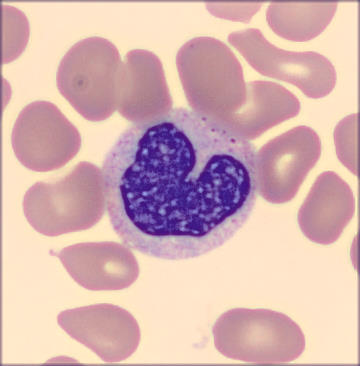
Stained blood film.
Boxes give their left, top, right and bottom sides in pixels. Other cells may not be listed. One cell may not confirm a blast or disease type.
left=99, top=107, right=256, bottom=262: metamyelocyte